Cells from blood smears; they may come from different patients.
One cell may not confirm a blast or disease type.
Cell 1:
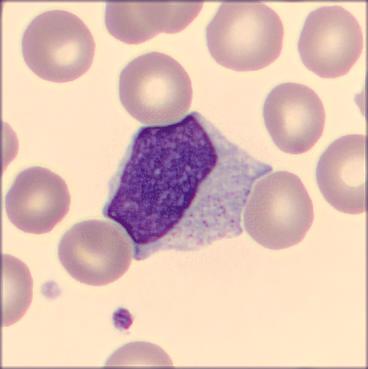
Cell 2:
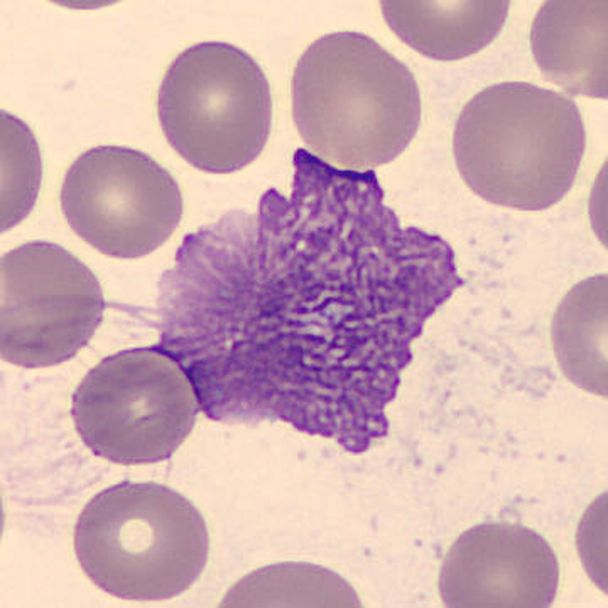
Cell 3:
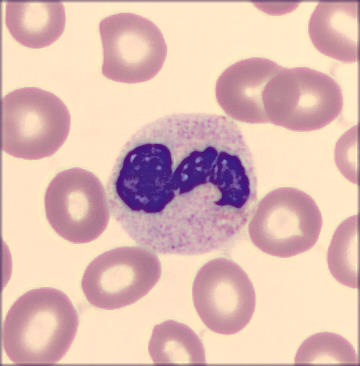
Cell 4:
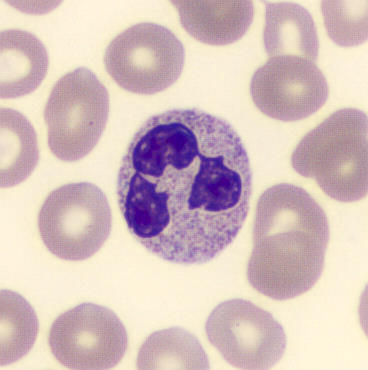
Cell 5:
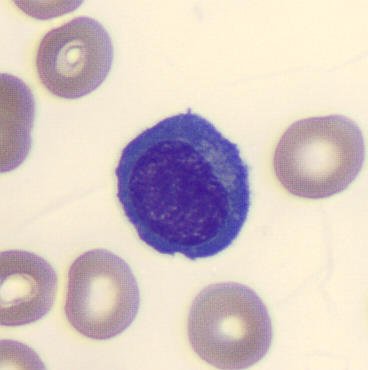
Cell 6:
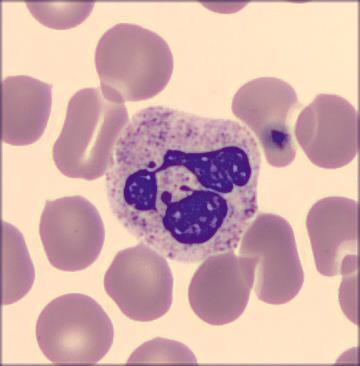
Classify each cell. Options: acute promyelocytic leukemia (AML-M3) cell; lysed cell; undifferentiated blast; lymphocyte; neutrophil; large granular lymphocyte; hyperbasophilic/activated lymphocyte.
Cell 1: large granular lymphocyte
Cell 2: lysed cell
Cell 3: neutrophil
Cell 4: neutrophil
Cell 5: hyperbasophilic/activated lymphocyte
Cell 6: neutrophil